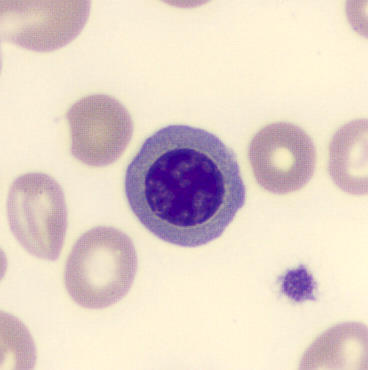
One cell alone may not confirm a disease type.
Peripheral blood smear.
The cell is an erythroblast.